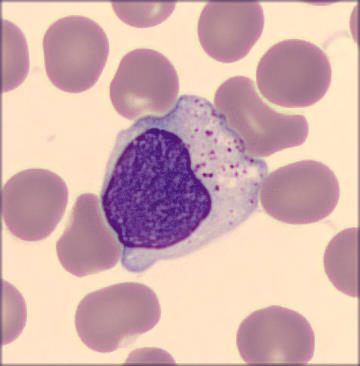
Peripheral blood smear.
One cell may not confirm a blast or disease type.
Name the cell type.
Large granular lymphocyte.